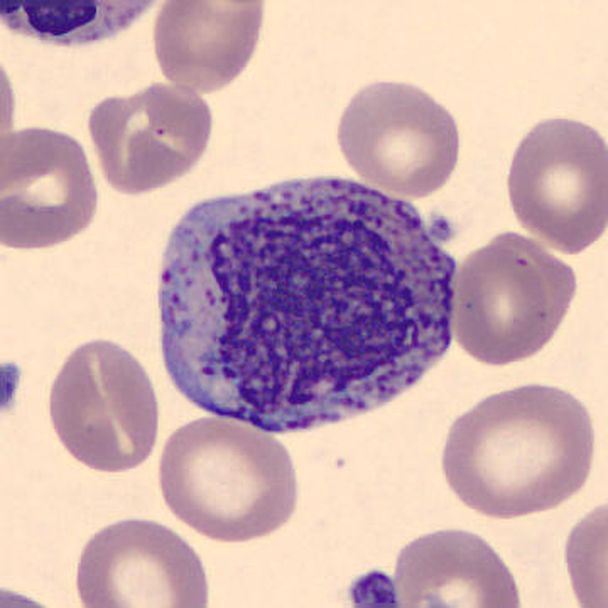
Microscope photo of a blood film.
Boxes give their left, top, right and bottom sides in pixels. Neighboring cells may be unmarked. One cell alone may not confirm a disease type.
Myelocyte: left=157, top=171, right=458, bottom=432